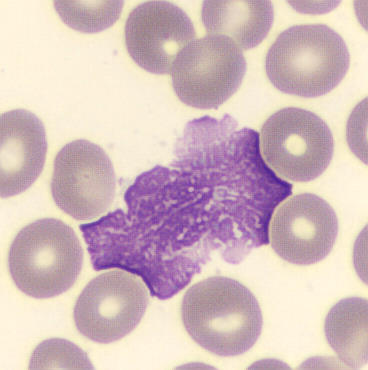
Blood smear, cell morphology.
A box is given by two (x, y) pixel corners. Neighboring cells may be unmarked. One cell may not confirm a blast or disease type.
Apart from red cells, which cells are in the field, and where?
Lysed cell: (83, 112)-(291, 300)